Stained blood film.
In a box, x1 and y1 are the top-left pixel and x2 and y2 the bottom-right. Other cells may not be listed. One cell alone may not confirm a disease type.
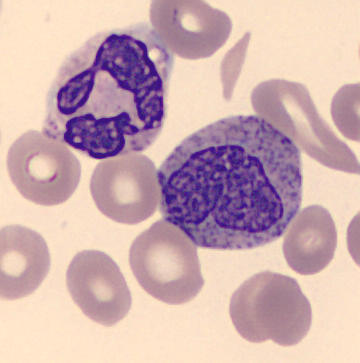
Metamyelocyte: x1=156 y1=114 x2=302 y2=253